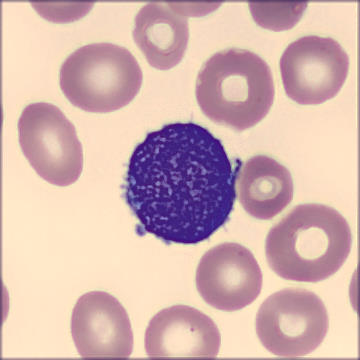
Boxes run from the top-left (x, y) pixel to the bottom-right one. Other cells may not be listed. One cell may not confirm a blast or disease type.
Stained blood film.
(122, 119) to (239, 247): undifferentiated blast